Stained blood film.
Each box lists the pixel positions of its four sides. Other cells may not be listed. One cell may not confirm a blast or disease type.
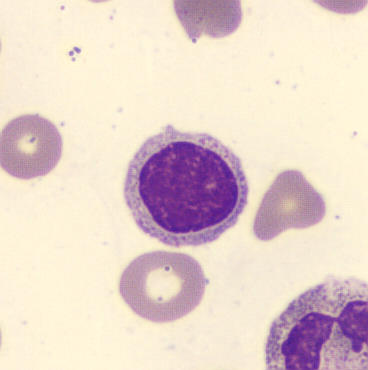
Lymphocyte: left=122, top=124, right=250, bottom=249